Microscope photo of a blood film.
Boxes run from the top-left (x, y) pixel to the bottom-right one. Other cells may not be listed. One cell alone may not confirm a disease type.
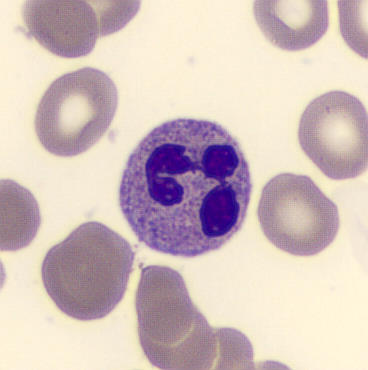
(115, 116) to (256, 262): neutrophil